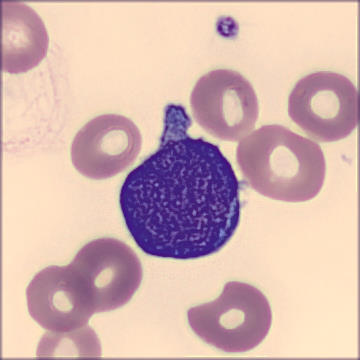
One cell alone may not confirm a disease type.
Stained blood film.
This is an undifferentiated blast.